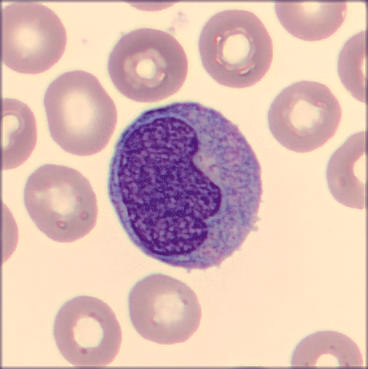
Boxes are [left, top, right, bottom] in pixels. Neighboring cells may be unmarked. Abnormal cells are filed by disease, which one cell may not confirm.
Microscope photo of a blood film.
Monocyte: [105, 100, 263, 271]